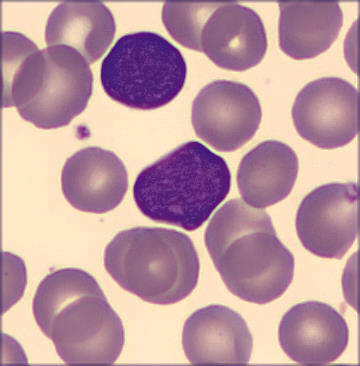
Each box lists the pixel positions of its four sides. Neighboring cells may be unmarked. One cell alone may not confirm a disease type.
Blood smear, cell morphology.
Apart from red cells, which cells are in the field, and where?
Follicular lymphoma cell: left=98, top=30, right=187, bottom=110
Follicular lymphoma cell: left=131, top=138, right=232, bottom=230